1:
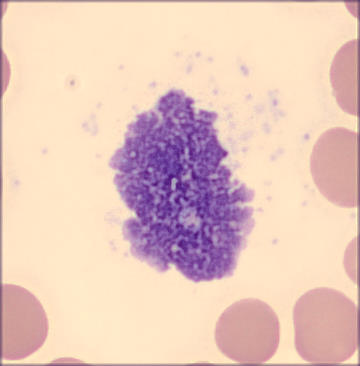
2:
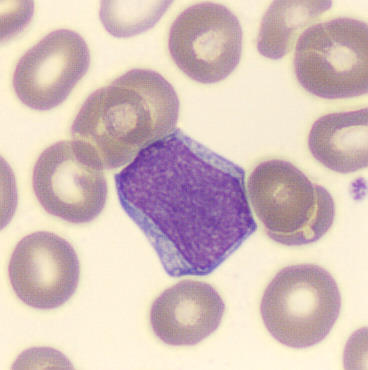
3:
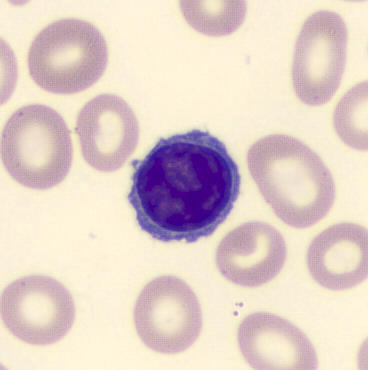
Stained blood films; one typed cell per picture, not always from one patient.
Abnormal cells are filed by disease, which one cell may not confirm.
1: lysed cell
2: undifferentiated blast
3: lymphocyte